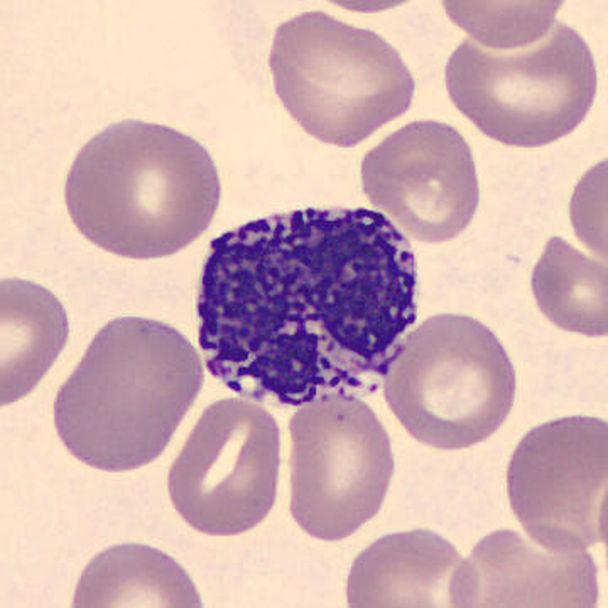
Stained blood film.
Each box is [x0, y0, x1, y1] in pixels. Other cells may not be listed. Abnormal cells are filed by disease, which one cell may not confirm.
Basophil: [192, 202, 423, 409]